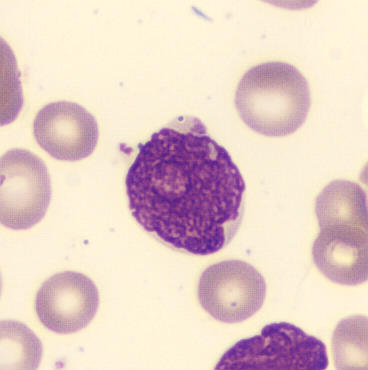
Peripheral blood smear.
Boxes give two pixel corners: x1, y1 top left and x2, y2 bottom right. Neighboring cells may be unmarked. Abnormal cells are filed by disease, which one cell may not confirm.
Lymphoblast: x1=123 y1=114 x2=249 y2=258